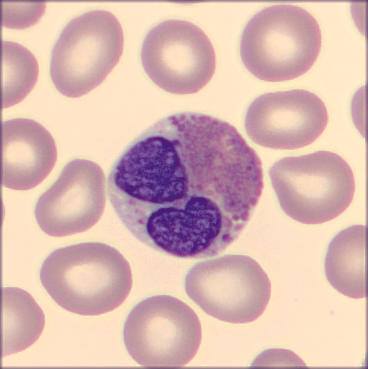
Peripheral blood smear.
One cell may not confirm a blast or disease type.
Classified as an eosinophil.